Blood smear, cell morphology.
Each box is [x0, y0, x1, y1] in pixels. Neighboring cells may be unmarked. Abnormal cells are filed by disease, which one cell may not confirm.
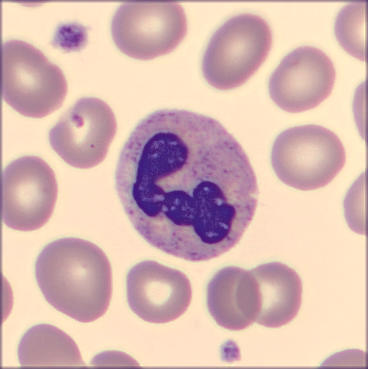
Neutrophil: [114, 107, 258, 263]